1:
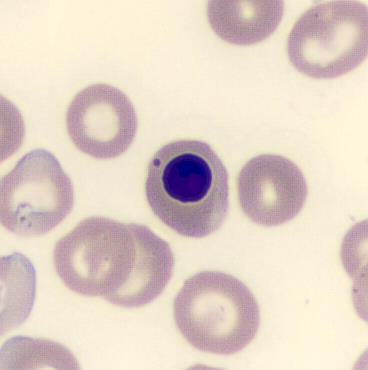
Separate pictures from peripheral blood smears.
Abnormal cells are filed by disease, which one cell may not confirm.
Erythroblast.
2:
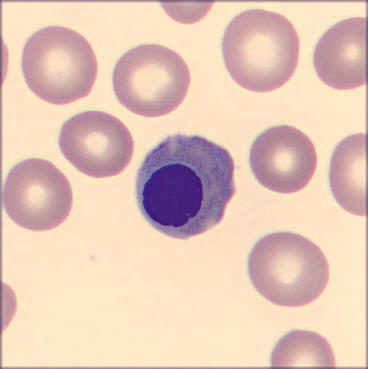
Erythroblast.
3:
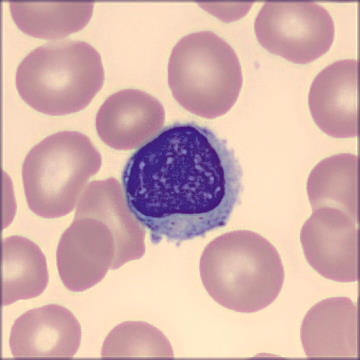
Large granular lymphocyte.